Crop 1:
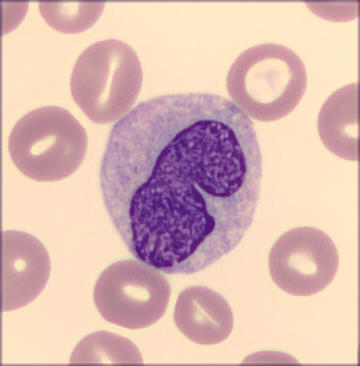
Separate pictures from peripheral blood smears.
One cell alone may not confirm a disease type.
Monocyte.
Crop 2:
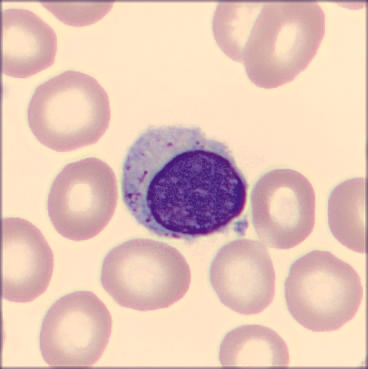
Large granular lymphocyte.
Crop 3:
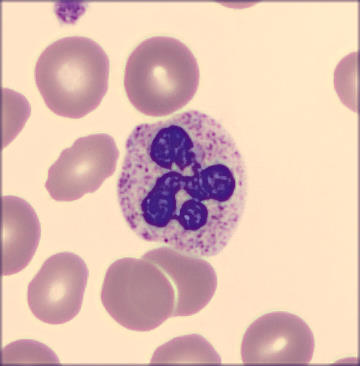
Neutrophil.
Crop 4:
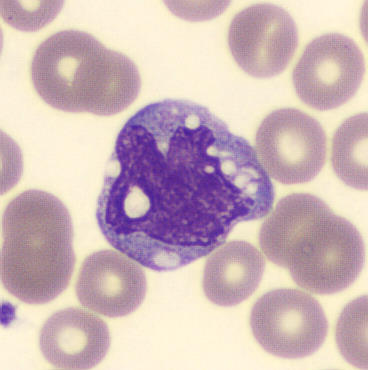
Monocyte.